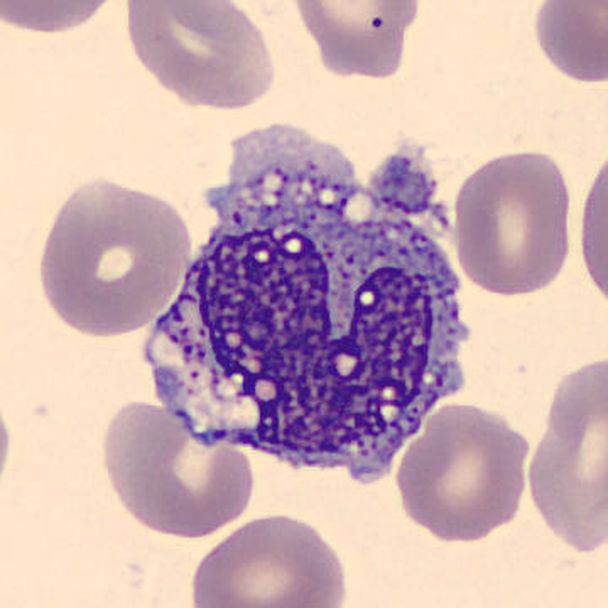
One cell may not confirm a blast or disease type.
Stained blood film.
The cell is a monocyte.